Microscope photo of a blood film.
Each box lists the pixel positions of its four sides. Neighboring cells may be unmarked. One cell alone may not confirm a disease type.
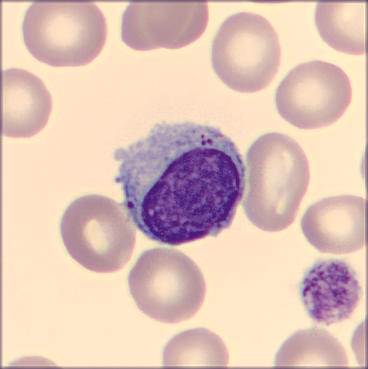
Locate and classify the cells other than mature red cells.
Large granular lymphocyte: left=115, top=119, right=246, bottom=246